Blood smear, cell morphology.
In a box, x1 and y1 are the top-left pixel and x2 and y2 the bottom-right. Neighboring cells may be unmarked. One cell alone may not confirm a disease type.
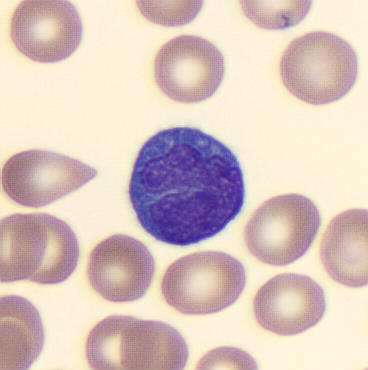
Hyperbasophilic/activated lymphocyte: x1=125 y1=121 x2=250 y2=249